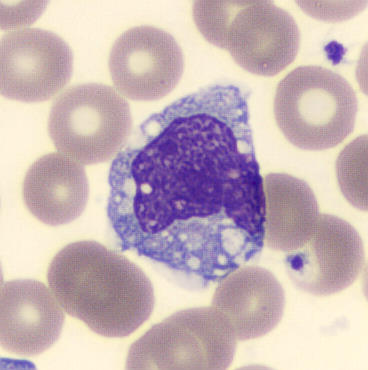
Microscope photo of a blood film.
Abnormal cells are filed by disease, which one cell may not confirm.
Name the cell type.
The cell is a monocyte.